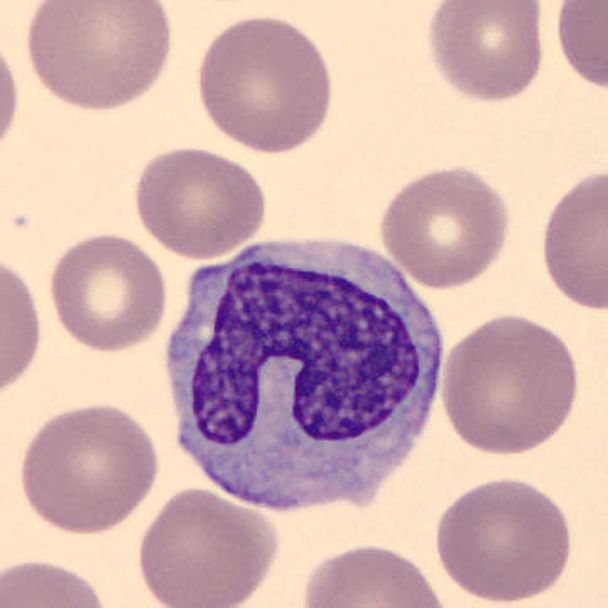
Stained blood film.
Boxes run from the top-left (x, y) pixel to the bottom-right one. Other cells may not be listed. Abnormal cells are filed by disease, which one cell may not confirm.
(161, 233) to (444, 514): monocyte